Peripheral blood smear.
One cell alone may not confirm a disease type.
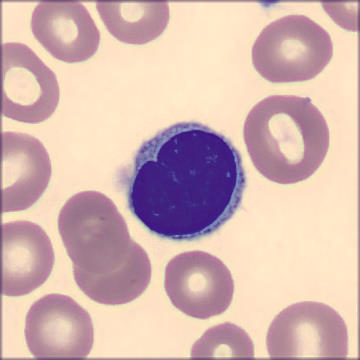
Sézary cell.